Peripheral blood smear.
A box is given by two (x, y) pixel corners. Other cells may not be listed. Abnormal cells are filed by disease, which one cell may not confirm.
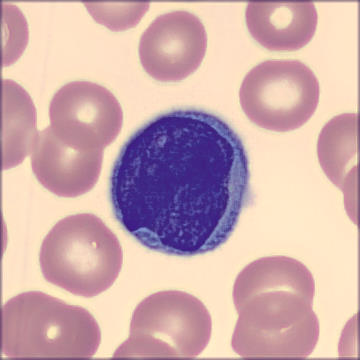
(107, 106)-(254, 258): Sézary cell